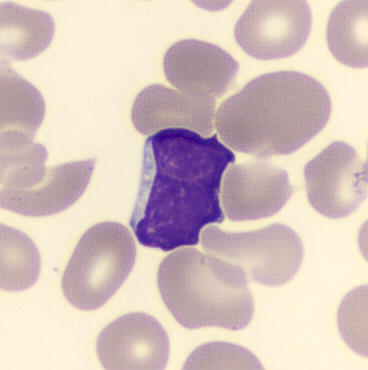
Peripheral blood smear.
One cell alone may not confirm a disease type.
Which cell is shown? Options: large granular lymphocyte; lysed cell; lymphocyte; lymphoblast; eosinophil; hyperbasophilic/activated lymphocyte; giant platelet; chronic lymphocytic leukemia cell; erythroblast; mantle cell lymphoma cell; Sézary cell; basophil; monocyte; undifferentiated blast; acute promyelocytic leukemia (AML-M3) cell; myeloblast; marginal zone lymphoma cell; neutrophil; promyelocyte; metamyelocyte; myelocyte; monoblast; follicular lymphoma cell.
This is a chronic lymphocytic leukemia cell.